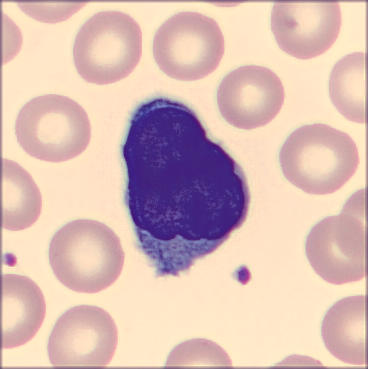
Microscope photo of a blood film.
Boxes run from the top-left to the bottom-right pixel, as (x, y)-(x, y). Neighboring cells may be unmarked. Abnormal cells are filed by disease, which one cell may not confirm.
(117, 96)-(251, 276): Sézary cell